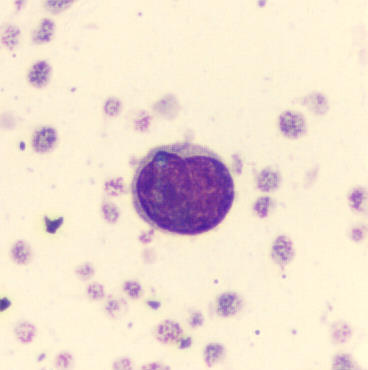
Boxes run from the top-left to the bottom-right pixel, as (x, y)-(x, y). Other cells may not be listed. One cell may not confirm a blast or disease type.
Microscope photo of a blood film.
(131, 138)-(236, 237): Sézary cell